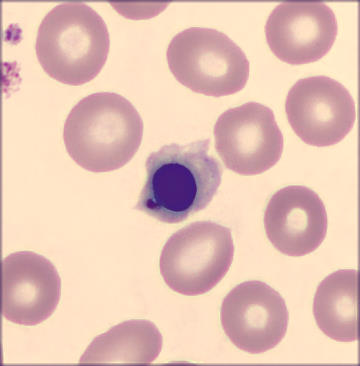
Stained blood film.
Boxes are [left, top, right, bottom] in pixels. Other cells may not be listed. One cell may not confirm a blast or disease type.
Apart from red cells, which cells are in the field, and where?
Erythroblast: [134, 141, 221, 223]